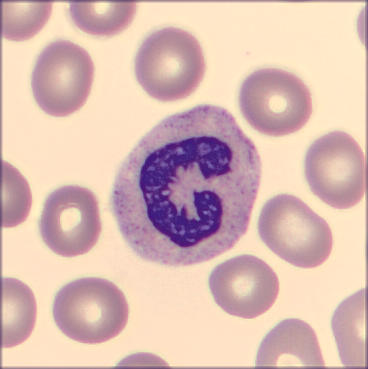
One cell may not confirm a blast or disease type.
Stained blood film.
Cell type: neutrophil.